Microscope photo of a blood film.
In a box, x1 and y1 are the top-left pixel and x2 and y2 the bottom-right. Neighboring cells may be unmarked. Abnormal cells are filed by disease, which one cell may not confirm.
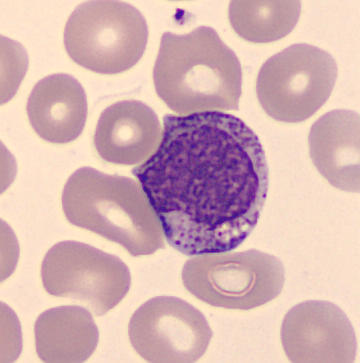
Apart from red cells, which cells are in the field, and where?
Myelocyte: x1=135 y1=107 x2=270 y2=256